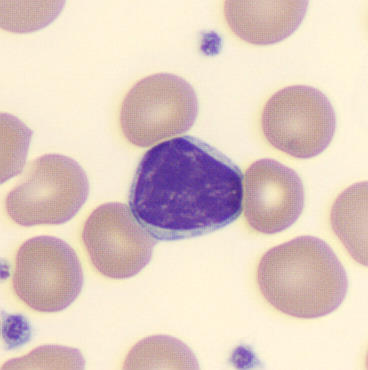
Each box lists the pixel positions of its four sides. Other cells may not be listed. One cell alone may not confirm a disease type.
Blood smear, cell morphology.
Chronic lymphocytic leukemia cell: left=127, top=133, right=244, bottom=243